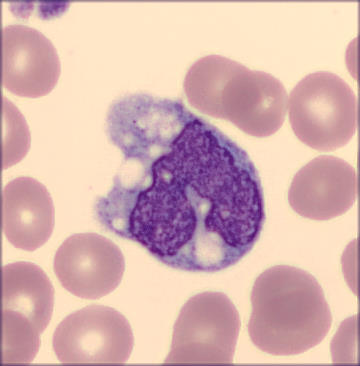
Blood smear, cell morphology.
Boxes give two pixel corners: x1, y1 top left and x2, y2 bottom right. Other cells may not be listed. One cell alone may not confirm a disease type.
Monocyte: x1=91 y1=94 x2=267 y2=275